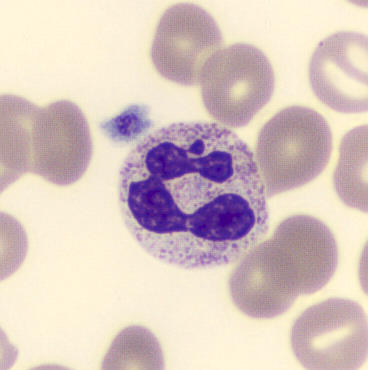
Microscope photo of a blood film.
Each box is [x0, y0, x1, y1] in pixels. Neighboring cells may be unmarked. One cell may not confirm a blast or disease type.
Neutrophil: [116, 118, 270, 271]